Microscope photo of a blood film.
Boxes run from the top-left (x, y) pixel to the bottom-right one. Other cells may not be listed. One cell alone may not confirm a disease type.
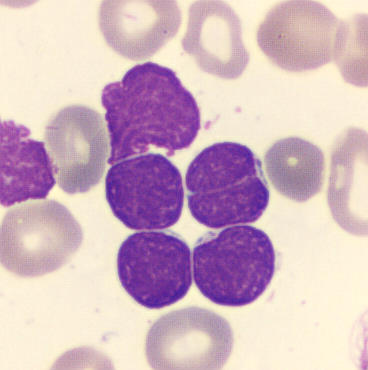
5 cells are marked: follicular lymphoma cell (4) and lysed cell (1).
(86, 51) to (207, 143): lysed cell
(102, 151) to (186, 232): follicular lymphoma cell
(107, 229) to (199, 292): follicular lymphoma cell
(185, 139) to (268, 228): follicular lymphoma cell
(191, 225) to (278, 306): follicular lymphoma cell